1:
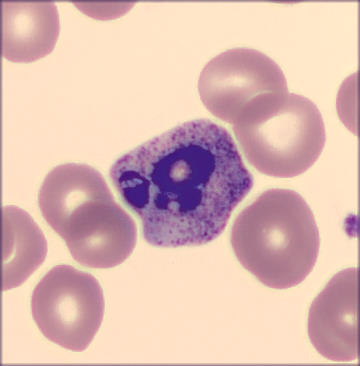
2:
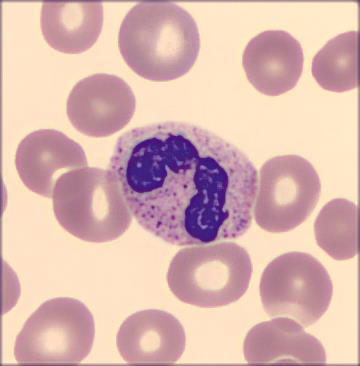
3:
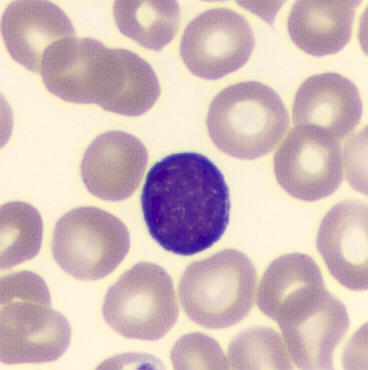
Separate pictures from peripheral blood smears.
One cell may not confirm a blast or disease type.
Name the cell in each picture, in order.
1: neutrophil
2: neutrophil
3: marginal zone lymphoma cell